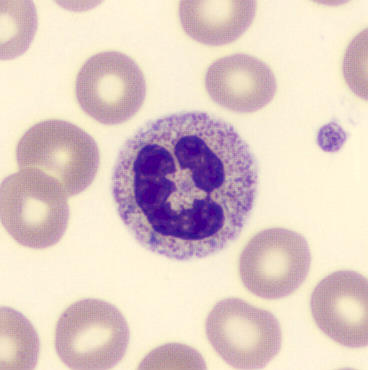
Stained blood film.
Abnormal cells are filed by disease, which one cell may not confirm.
This is a neutrophil.